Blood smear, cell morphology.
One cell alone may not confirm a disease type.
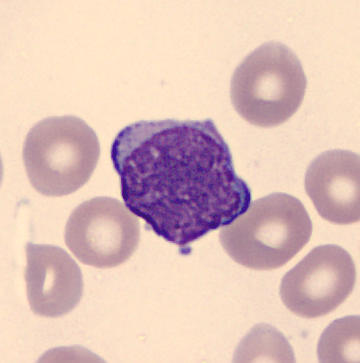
Cell type: lymphoblast.